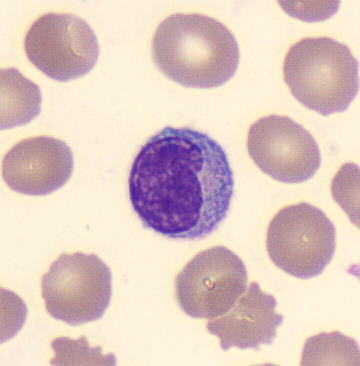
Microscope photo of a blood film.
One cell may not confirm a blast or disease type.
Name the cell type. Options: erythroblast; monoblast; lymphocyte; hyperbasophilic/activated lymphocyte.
The cell is a lymphocyte.